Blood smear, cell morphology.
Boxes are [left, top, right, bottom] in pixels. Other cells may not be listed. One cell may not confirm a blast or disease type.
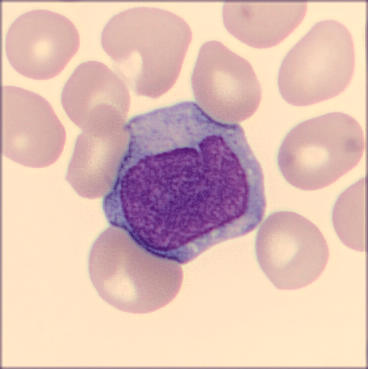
[102, 100, 266, 263]: hyperbasophilic/activated lymphocyte